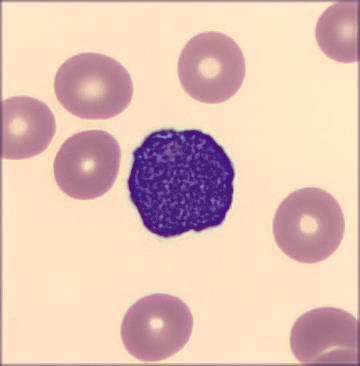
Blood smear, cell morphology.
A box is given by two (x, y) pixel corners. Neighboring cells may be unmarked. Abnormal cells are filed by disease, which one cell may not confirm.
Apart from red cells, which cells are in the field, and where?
Lymphoblast: (125, 124)-(236, 238)